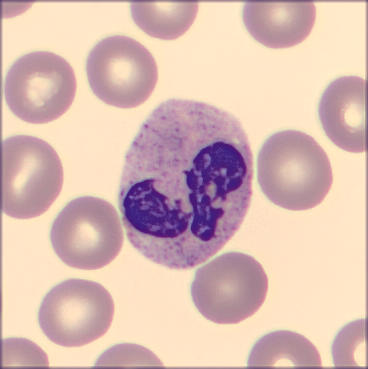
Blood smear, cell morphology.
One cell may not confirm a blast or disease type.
Cell type: neutrophil.